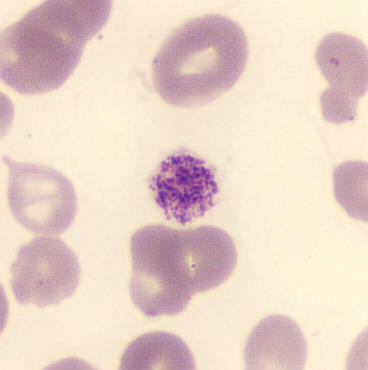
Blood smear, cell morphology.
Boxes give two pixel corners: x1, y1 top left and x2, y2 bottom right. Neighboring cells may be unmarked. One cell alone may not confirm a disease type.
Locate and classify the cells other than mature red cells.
Giant platelet: x1=145 y1=149 x2=225 y2=225